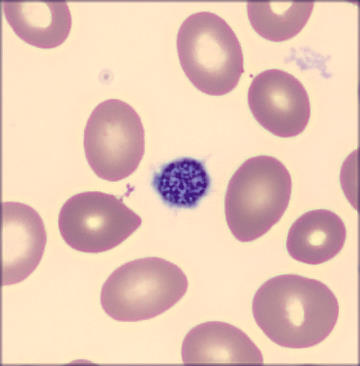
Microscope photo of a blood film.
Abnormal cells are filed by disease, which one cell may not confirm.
Classified as a giant platelet.